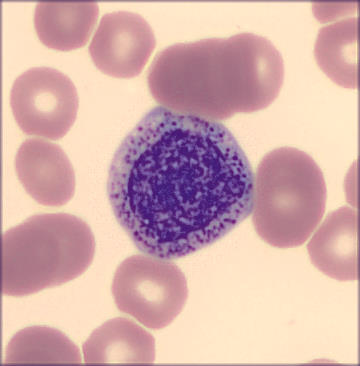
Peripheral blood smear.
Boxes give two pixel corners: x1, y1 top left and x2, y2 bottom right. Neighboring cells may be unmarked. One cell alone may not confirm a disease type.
Myelocyte: x1=105 y1=104 x2=253 y2=258